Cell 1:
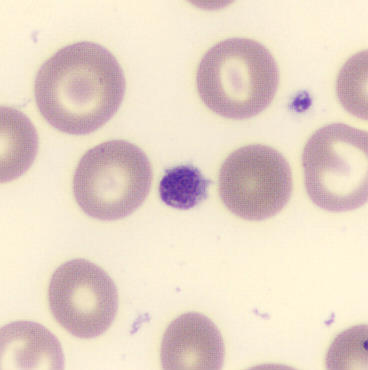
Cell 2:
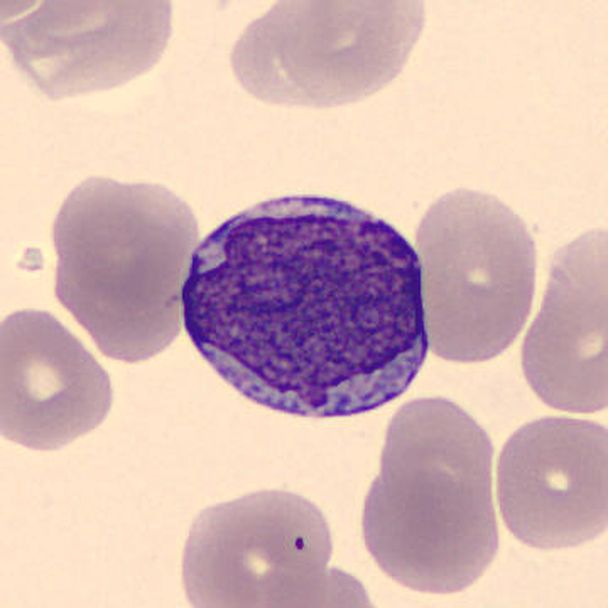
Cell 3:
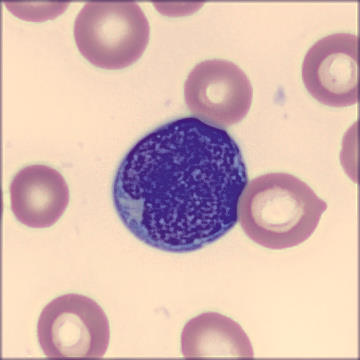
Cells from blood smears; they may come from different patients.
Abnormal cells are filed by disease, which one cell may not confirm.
Cell 1: giant platelet
Cell 2: myeloblast
Cell 3: undifferentiated blast